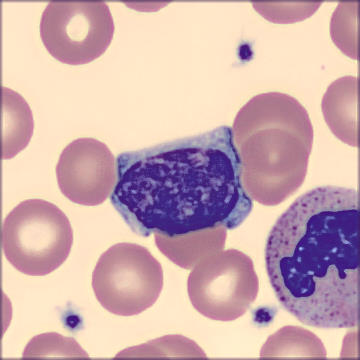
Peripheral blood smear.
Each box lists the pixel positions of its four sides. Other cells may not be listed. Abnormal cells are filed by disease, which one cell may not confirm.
Chronic lymphocytic leukemia cell: left=110, top=125, right=252, bottom=270